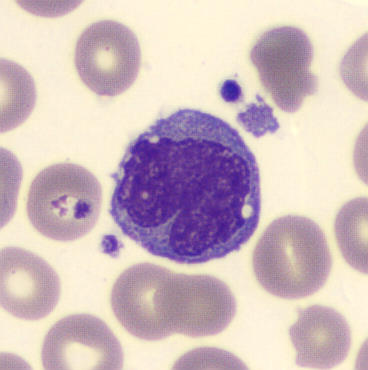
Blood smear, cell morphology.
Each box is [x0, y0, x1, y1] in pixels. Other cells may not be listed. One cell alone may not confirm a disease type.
Monocyte: [107, 107, 263, 267]